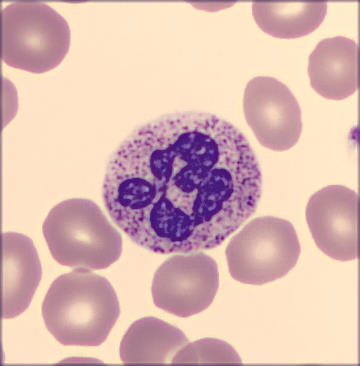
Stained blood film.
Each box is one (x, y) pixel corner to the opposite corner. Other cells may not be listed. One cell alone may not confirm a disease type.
Neutrophil: (101, 105) to (262, 256)